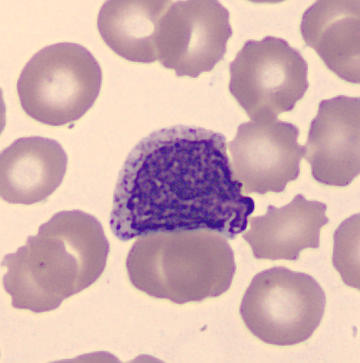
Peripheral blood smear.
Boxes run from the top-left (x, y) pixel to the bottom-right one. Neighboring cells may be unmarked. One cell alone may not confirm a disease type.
Myelocyte: (108, 121) to (253, 243)